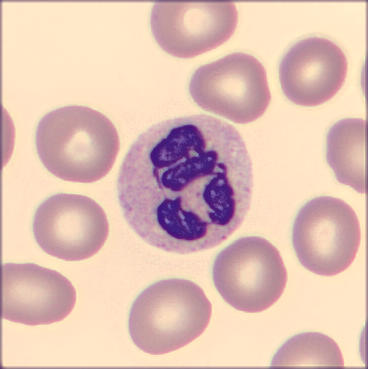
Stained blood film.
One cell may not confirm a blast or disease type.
Classified as a neutrophil.